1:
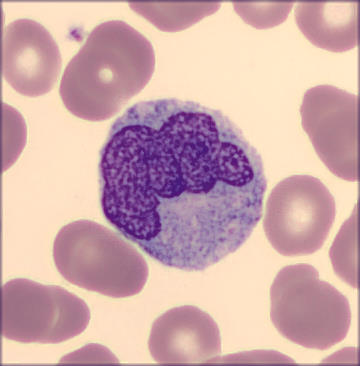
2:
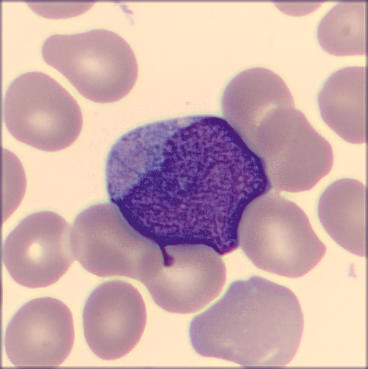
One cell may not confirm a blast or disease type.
Separate pictures from peripheral blood smears.
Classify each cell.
1: monocyte
2: myeloblast